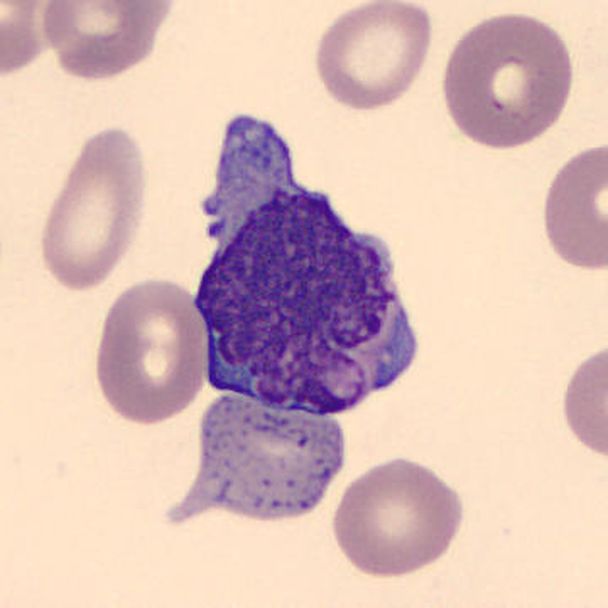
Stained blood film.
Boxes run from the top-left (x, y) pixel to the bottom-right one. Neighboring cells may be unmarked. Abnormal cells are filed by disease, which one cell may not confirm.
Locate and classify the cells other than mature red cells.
Monoblast: (178, 106) to (410, 404)